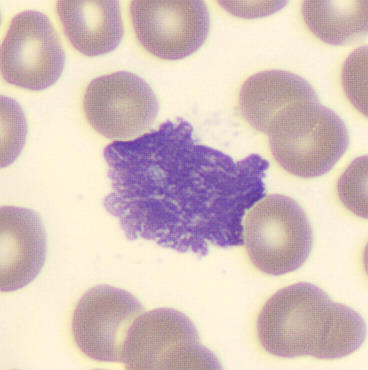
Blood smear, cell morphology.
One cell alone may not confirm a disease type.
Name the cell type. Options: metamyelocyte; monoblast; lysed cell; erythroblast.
This is a lysed cell.